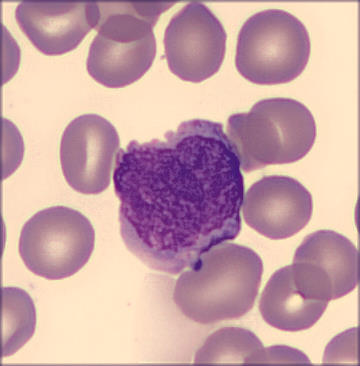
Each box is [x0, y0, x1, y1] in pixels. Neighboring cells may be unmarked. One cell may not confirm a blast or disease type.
Blood smear, cell morphology.
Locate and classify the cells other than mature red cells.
Acute promyelocytic leukemia (AML-M3) cell: [109, 119, 244, 273]